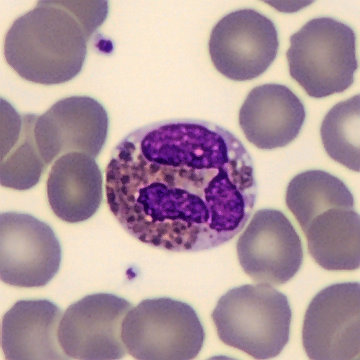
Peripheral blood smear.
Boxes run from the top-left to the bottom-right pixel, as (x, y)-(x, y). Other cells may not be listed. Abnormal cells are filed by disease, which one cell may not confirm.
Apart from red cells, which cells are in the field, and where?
Eosinophil: (103, 115)-(259, 254)